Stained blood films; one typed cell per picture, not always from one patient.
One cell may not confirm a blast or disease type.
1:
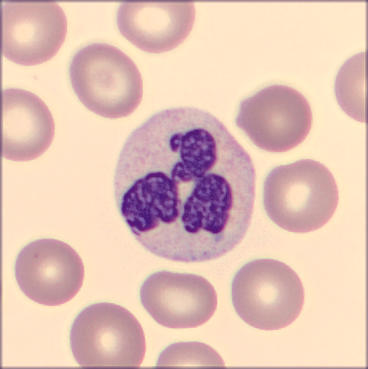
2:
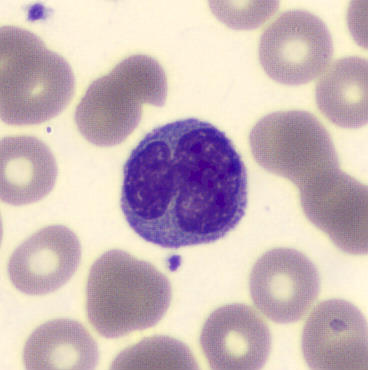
1: neutrophil
2: monocyte